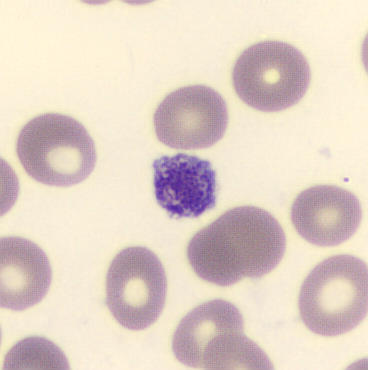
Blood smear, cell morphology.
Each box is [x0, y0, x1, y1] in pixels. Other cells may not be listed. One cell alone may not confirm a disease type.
Giant platelet: [149, 153, 223, 220]